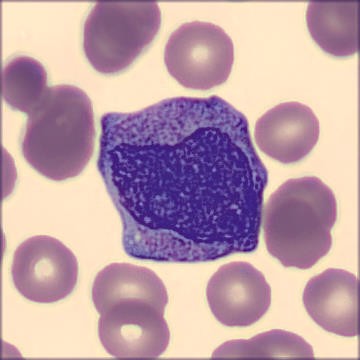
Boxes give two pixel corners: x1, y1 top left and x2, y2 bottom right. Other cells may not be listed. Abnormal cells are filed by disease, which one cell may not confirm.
Microscope photo of a blood film.
Acute promyelocytic leukemia (AML-M3) cell: x1=95 y1=94 x2=270 y2=265